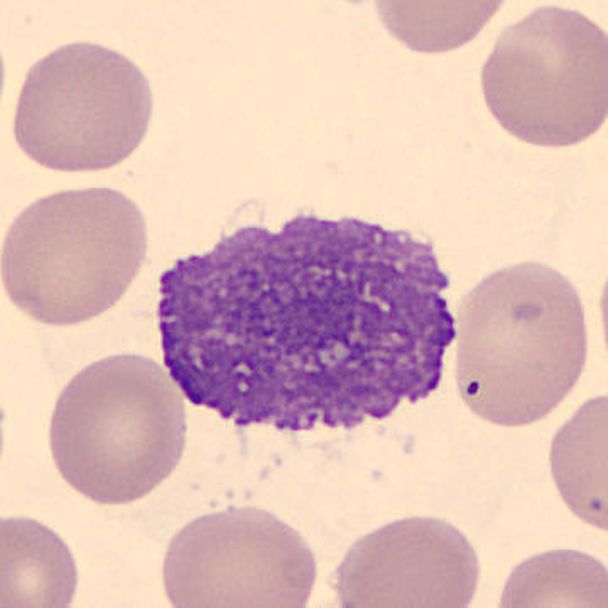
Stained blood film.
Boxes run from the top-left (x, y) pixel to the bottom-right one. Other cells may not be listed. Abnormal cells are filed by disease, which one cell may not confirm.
(154, 202) to (457, 434): lysed cell